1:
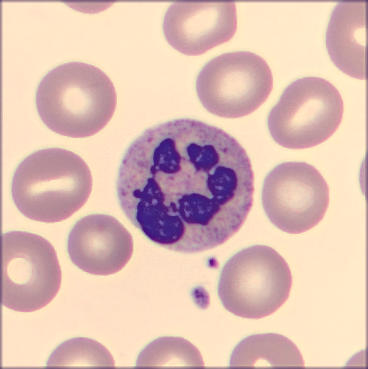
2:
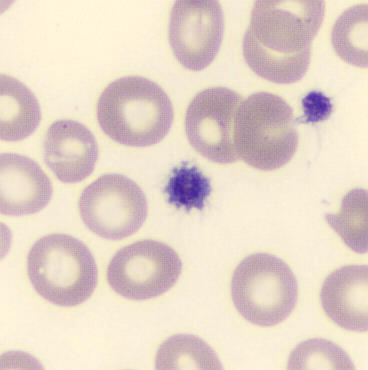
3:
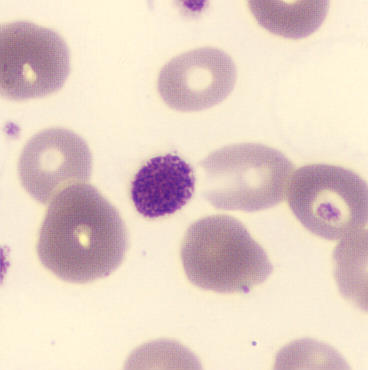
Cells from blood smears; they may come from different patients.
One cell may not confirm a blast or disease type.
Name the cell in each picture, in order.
1: neutrophil
2: giant platelet
3: giant platelet